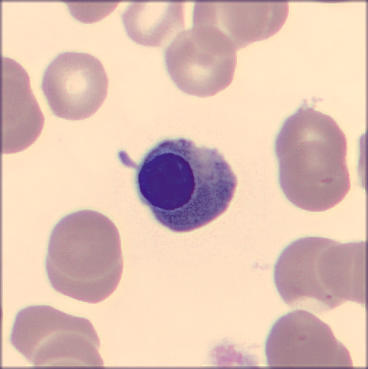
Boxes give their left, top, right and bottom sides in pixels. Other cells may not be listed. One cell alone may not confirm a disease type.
Blood smear, cell morphology.
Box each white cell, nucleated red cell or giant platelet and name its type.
Erythroblast: left=133, top=135, right=236, bottom=233